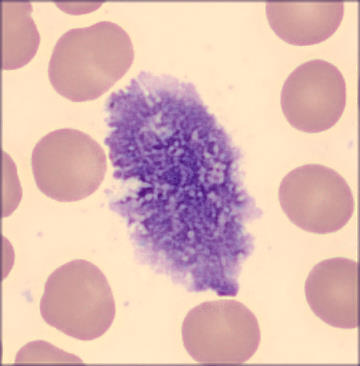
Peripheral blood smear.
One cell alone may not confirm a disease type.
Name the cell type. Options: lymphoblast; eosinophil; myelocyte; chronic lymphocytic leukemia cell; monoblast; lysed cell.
This is a lysed cell.